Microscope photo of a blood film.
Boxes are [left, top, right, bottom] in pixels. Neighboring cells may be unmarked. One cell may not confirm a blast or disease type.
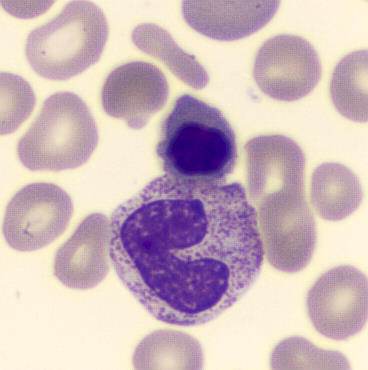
Metamyelocyte: [104, 172, 266, 329]
Erythroblast: [152, 97, 239, 167]